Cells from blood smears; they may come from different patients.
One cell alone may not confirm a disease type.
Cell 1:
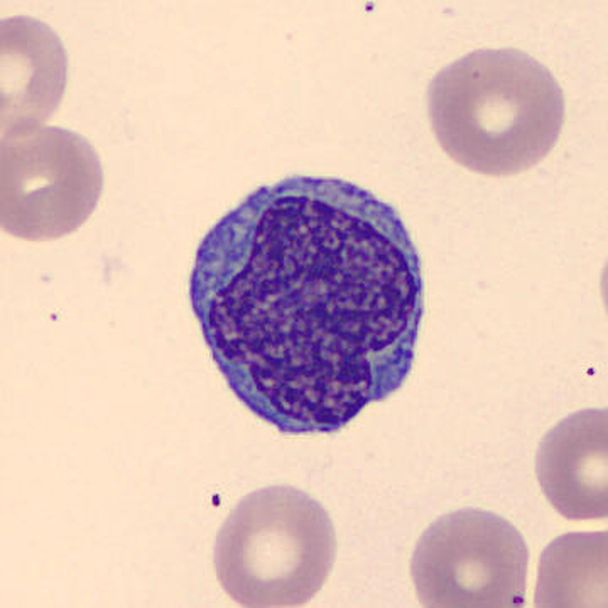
Monoblast.
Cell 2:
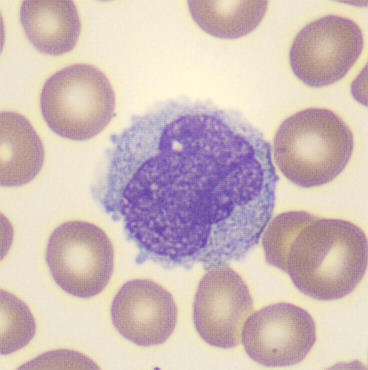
Monocyte.